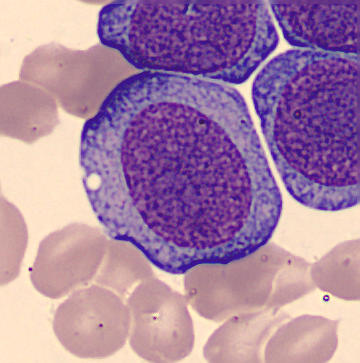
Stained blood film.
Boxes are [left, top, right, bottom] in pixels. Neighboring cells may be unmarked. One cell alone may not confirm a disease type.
[79, 72, 278, 274]: monoblast
[252, 37, 359, 214]: monoblast